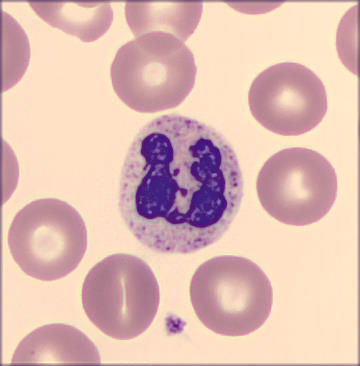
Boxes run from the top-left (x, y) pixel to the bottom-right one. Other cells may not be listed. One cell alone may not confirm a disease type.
Microscope photo of a blood film.
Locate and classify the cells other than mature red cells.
Neutrophil: (116, 114) to (244, 256)